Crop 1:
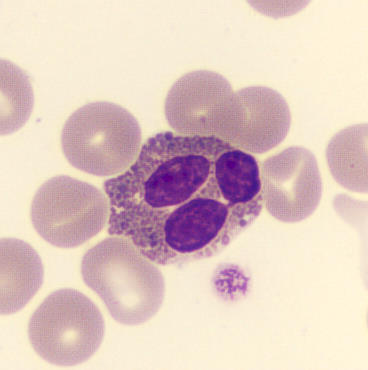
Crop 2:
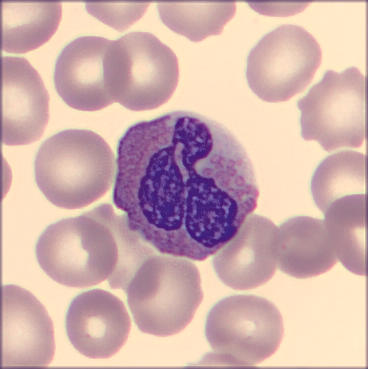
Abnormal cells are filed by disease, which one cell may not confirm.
Separate pictures from peripheral blood smears.
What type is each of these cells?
Crop 1: eosinophil
Crop 2: eosinophil